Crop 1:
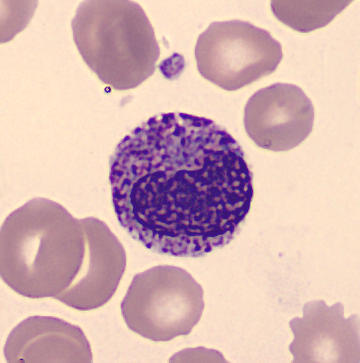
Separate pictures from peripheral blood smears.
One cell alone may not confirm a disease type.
Metamyelocyte.
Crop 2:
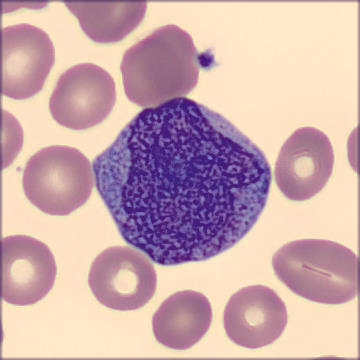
Acute promyelocytic leukemia (AML-M3) cell.
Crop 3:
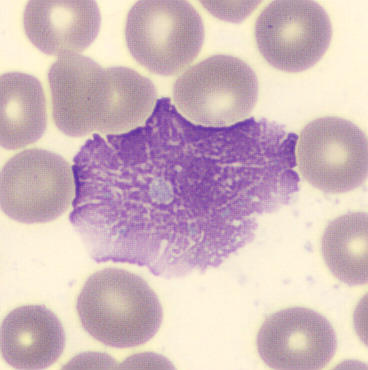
Lysed cell.
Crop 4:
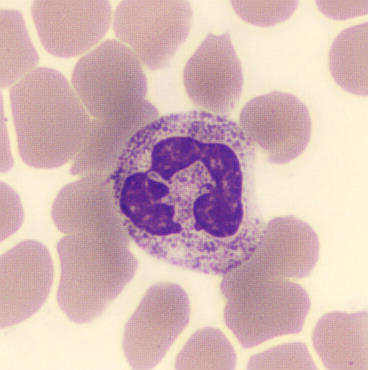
Neutrophil.